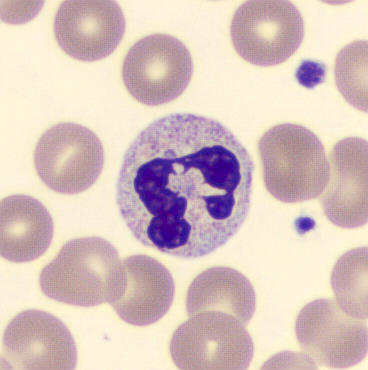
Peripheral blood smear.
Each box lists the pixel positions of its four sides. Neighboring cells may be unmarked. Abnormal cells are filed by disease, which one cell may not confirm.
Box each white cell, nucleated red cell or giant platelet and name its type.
Neutrophil: left=115, top=109, right=255, bottom=260